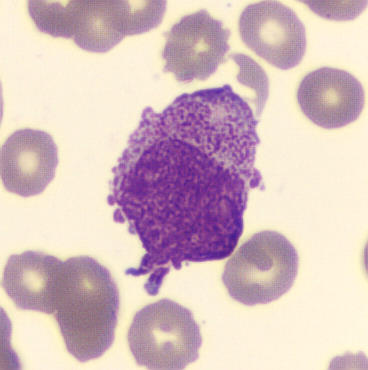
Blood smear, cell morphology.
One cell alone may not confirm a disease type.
Classified as an acute promyelocytic leukemia (AML-M3) cell.